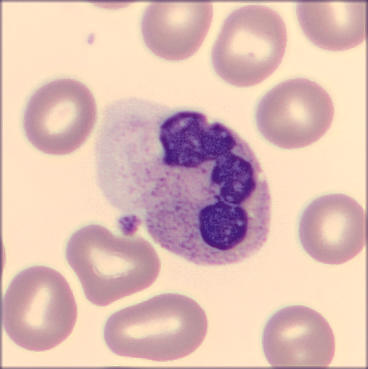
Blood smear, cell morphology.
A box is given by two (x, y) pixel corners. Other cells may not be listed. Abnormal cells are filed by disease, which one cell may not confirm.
Neutrophil: (139, 105)-(272, 269)